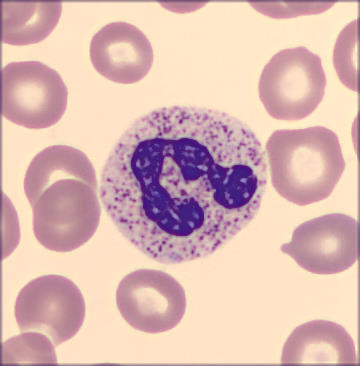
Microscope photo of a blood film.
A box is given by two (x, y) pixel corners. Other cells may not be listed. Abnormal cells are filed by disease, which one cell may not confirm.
Neutrophil: (98, 102)-(267, 266)